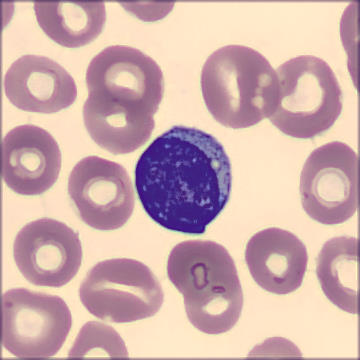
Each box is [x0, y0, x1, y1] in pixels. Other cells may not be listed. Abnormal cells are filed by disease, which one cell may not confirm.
Stained blood film.
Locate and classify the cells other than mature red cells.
Lymphocyte: [133, 122, 234, 234]